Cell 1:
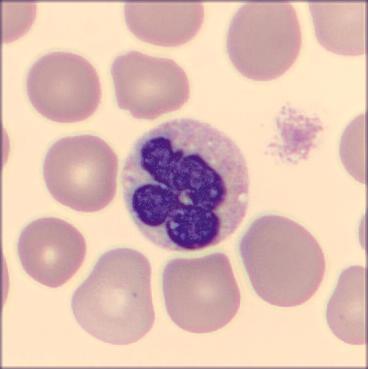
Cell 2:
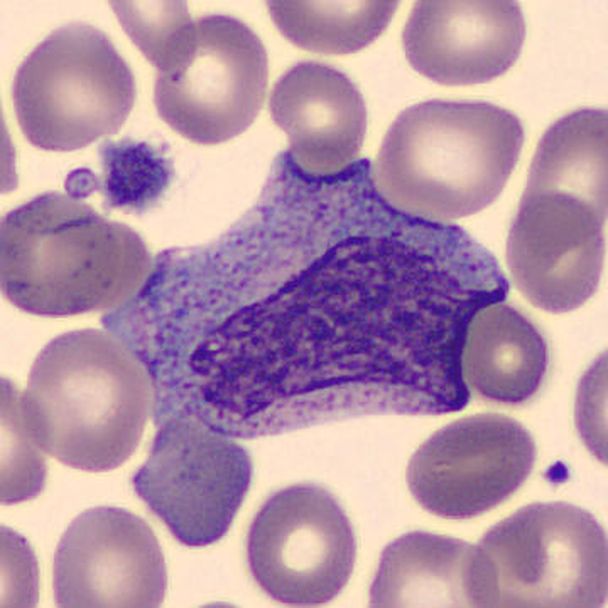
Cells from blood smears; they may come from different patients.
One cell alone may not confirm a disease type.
Cell 1: neutrophil
Cell 2: myelocyte